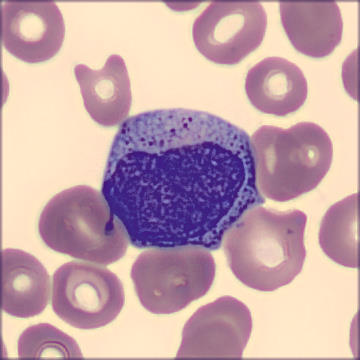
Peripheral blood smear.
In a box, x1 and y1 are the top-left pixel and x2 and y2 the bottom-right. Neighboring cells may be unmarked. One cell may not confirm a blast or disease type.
Acute promyelocytic leukemia (AML-M3) cell: x1=100 y1=103 x2=262 y2=252